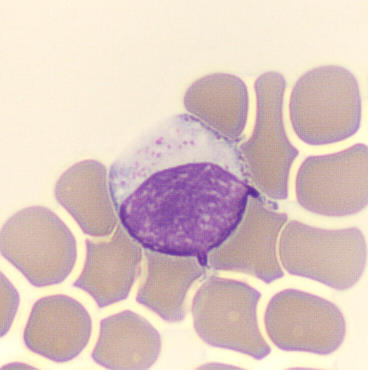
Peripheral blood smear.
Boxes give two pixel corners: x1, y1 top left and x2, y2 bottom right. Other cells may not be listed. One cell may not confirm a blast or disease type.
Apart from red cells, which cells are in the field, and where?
Large granular lymphocyte: x1=106 y1=113 x2=254 y2=261